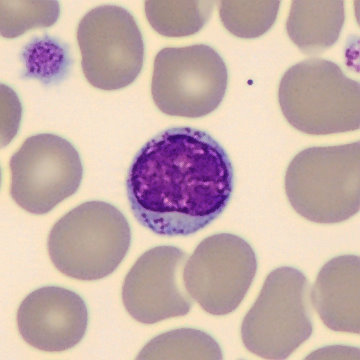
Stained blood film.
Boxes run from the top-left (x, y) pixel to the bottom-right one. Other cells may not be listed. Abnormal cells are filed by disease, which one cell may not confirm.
Lymphocyte: (125, 123) to (236, 237)